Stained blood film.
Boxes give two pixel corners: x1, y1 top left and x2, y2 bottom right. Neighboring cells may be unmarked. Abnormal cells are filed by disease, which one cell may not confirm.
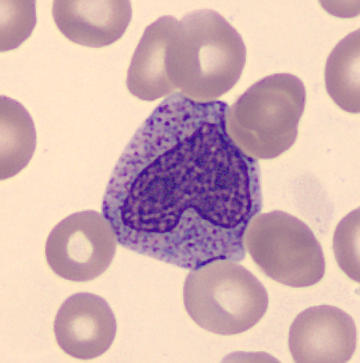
Metamyelocyte: x1=99 y1=94 x2=264 y2=272